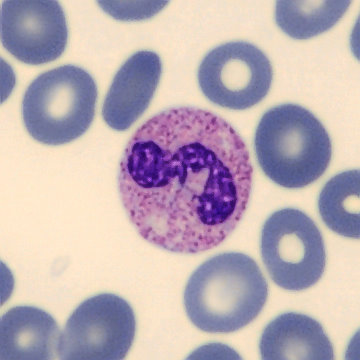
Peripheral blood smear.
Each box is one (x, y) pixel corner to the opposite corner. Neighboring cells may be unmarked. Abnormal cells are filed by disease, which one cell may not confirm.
(114, 104) to (256, 256): neutrophil